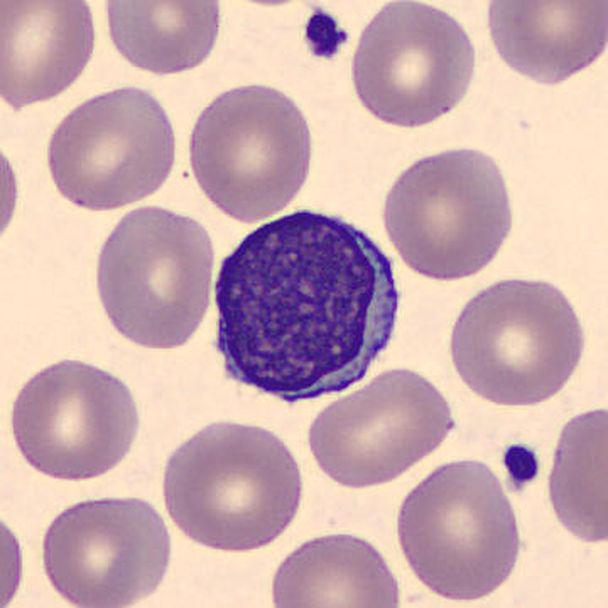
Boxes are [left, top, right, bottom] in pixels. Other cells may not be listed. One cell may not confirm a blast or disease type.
Stained blood film.
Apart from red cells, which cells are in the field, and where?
Lymphocyte: [212, 206, 401, 405]